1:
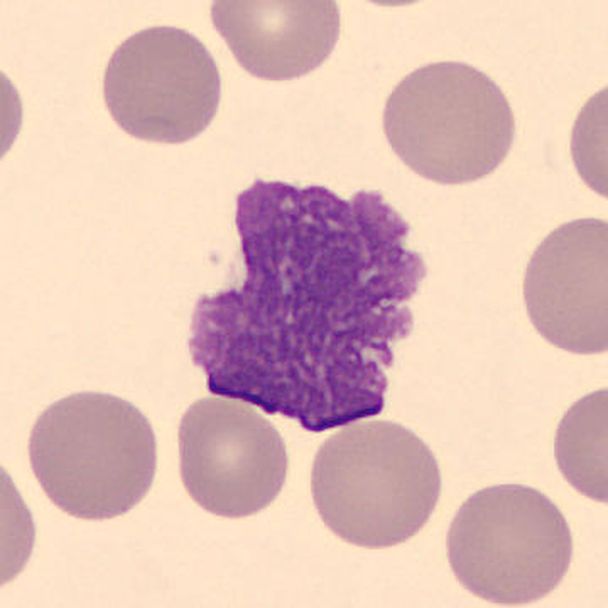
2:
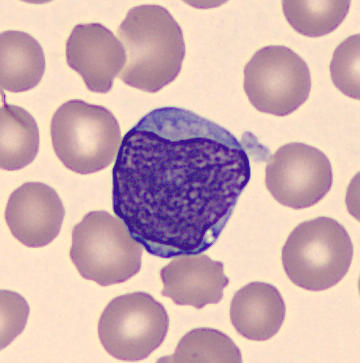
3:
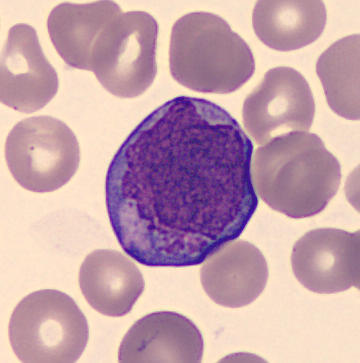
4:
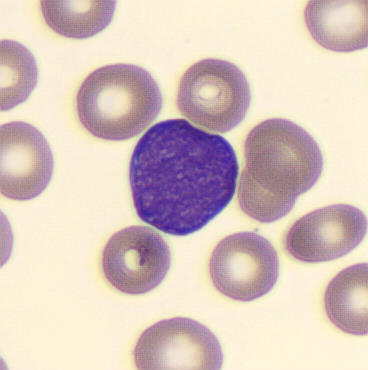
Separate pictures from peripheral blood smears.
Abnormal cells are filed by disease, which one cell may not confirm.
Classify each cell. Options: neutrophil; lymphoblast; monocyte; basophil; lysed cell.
1: lysed cell
2: lymphoblast
3: lymphoblast
4: lymphoblast